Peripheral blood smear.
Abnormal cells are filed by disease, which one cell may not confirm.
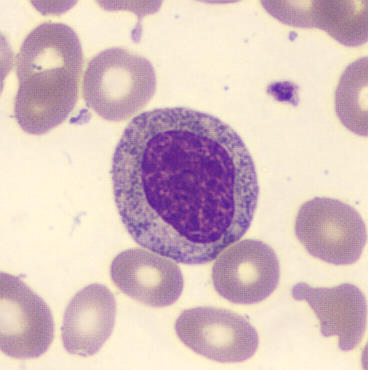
Classified as a myelocyte.